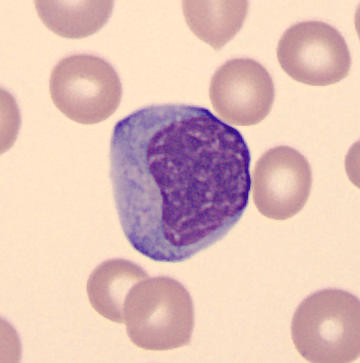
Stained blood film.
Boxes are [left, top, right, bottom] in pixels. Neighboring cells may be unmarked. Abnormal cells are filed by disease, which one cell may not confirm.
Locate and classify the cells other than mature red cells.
Hyperbasophilic/activated lymphocyte: [105, 99, 252, 264]